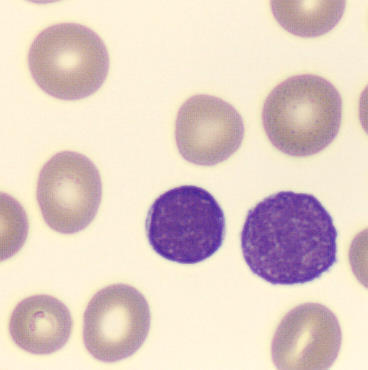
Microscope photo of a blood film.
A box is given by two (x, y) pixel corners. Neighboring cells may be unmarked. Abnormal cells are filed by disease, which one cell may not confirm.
Follicular lymphoma cell: (144, 181)-(227, 266)
Follicular lymphoma cell: (238, 188)-(338, 287)